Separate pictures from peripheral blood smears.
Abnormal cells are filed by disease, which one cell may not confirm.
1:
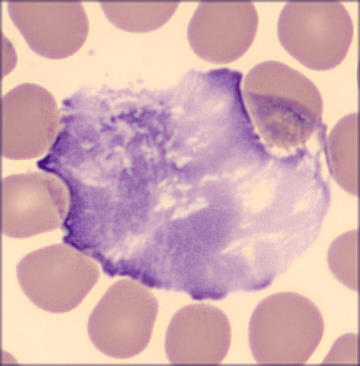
Lysed cell.
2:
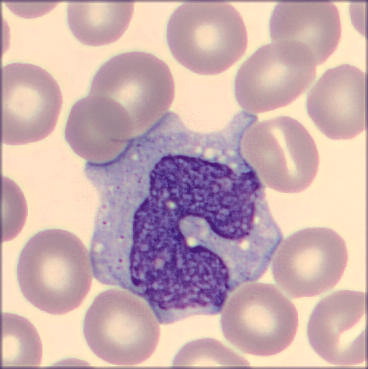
Monocyte.
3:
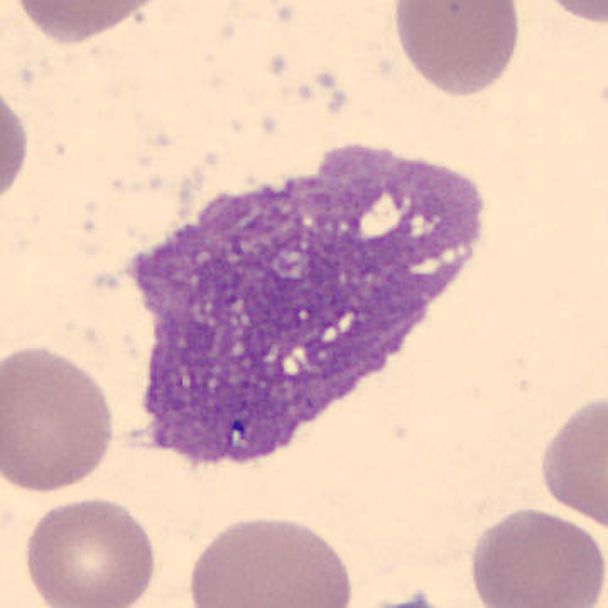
Lysed cell.
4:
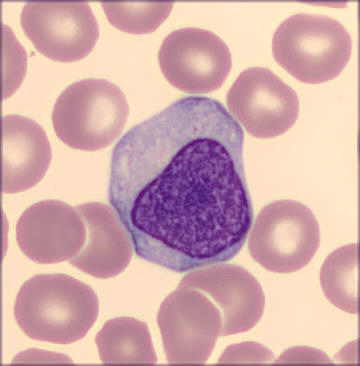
Hyperbasophilic/activated lymphocyte.
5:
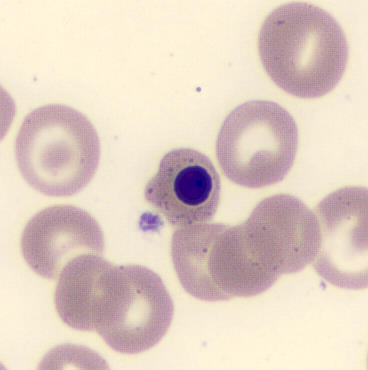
Erythroblast.
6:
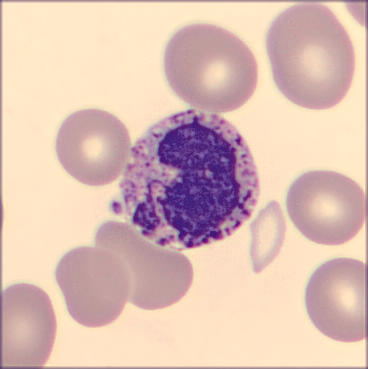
Basophil.